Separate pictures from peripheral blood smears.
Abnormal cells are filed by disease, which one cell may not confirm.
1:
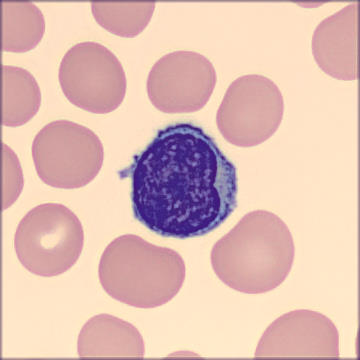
Chronic lymphocytic leukemia cell.
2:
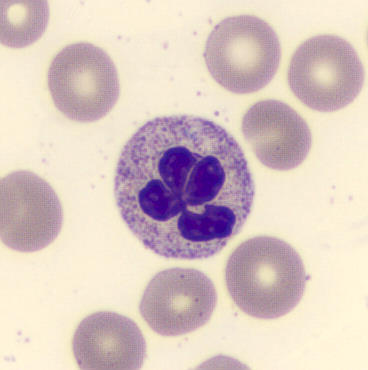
Neutrophil.
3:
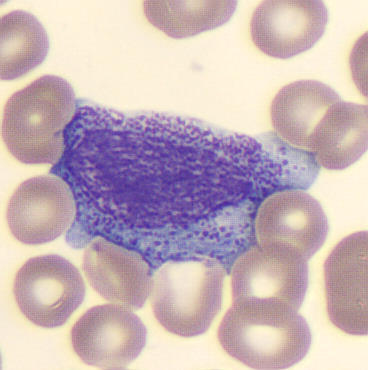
Promyelocyte.
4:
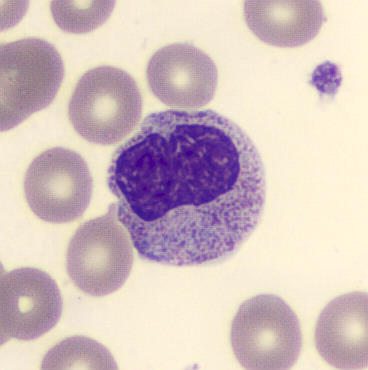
Metamyelocyte.
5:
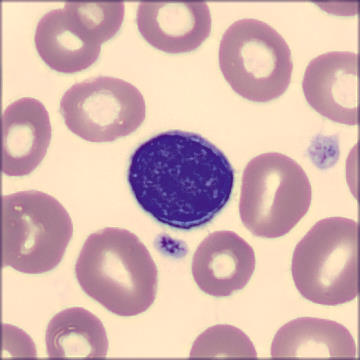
Lymphocyte.
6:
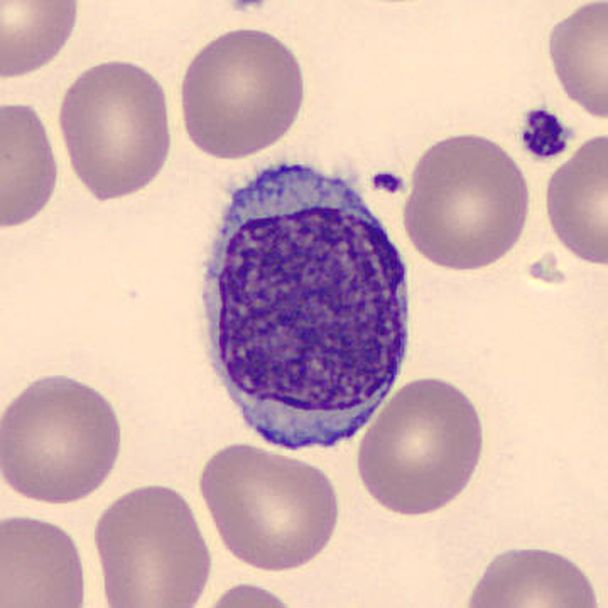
Marginal zone lymphoma cell.